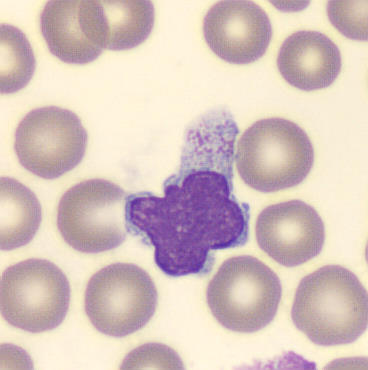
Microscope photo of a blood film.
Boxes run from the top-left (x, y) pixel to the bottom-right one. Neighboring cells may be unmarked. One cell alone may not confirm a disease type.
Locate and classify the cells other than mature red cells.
Large granular lymphocyte: (123, 107) to (252, 278)
Lysed cell: (211, 351) to (330, 369)